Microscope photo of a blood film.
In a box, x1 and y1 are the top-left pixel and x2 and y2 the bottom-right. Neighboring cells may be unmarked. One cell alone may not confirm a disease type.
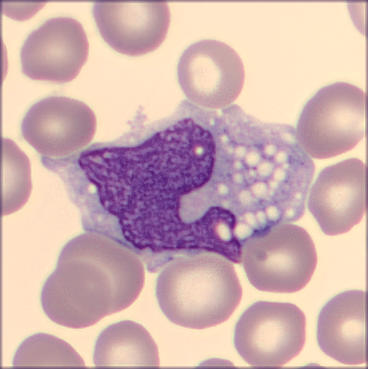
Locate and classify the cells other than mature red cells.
Monocyte: x1=68 y1=97 x2=312 y2=274